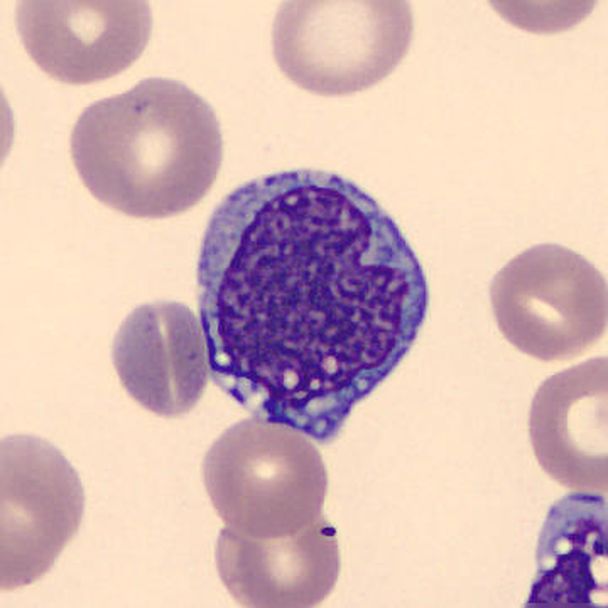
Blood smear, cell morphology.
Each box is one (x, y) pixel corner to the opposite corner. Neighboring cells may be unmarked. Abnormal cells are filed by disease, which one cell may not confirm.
(194, 164) to (431, 444): monoblast